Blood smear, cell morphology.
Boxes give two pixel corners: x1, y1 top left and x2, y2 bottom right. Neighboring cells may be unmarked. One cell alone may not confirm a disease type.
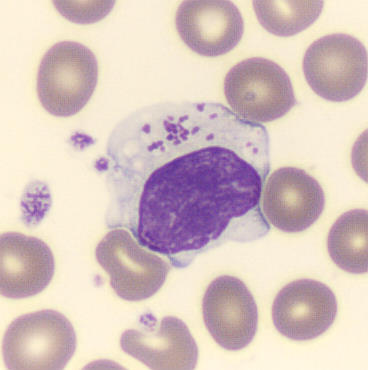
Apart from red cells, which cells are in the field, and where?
Large granular lymphocyte: x1=130 y1=114 x2=270 y2=266